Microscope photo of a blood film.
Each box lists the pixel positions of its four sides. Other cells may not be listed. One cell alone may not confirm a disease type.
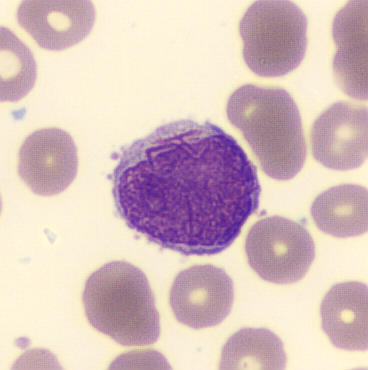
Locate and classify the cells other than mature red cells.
Acute promyelocytic leukemia (AML-M3) cell: left=109, top=117, right=262, bottom=259